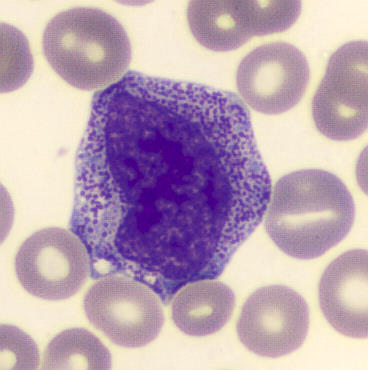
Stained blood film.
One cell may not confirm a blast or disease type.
Classified as a promyelocyte.